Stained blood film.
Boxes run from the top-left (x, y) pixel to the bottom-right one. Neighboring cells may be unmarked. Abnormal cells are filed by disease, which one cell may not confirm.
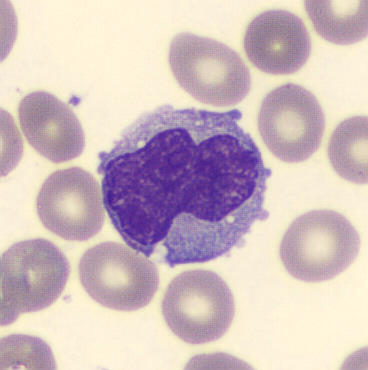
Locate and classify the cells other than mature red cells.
Monocyte: (95, 103) to (274, 268)